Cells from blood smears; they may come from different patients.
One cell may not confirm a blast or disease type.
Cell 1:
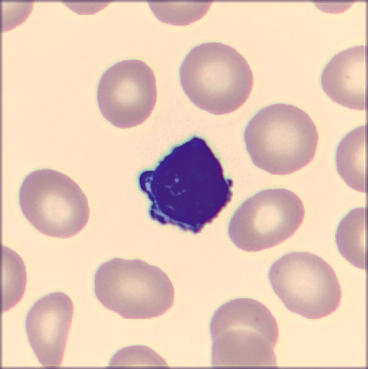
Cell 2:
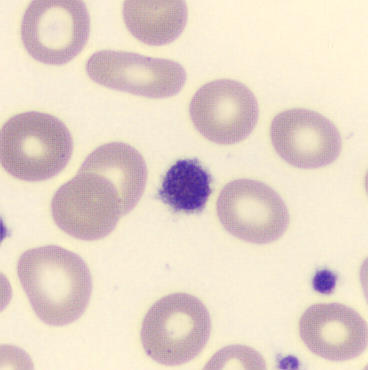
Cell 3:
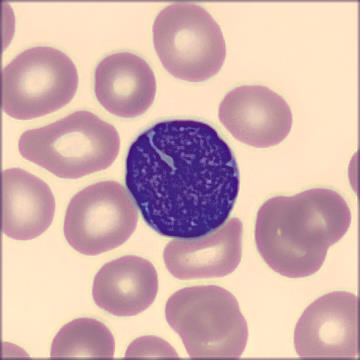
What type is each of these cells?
Cell 1: chronic lymphocytic leukemia cell
Cell 2: giant platelet
Cell 3: undifferentiated blast